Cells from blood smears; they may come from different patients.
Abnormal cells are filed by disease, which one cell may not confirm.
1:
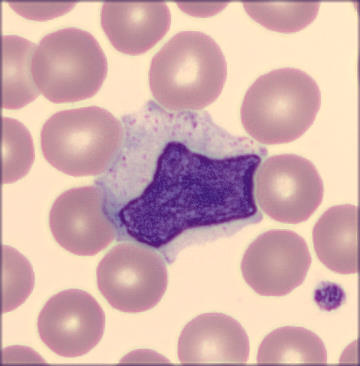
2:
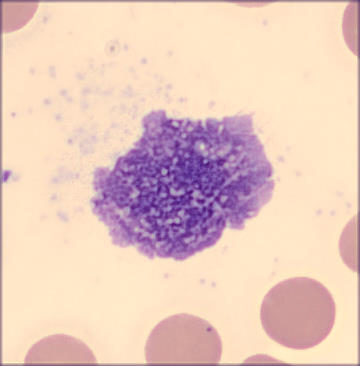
1: large granular lymphocyte
2: lysed cell